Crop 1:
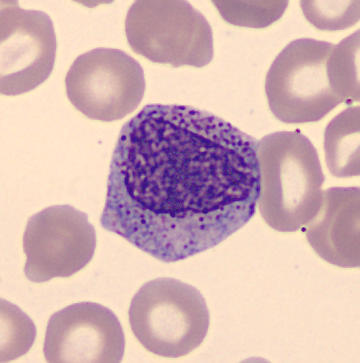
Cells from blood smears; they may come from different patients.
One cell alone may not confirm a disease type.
Myelocyte.
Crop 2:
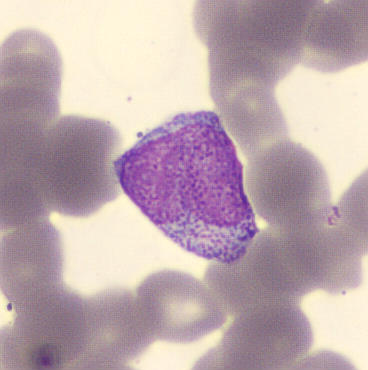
Monoblast.
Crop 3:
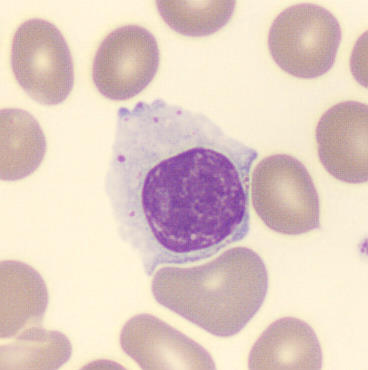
Large granular lymphocyte.
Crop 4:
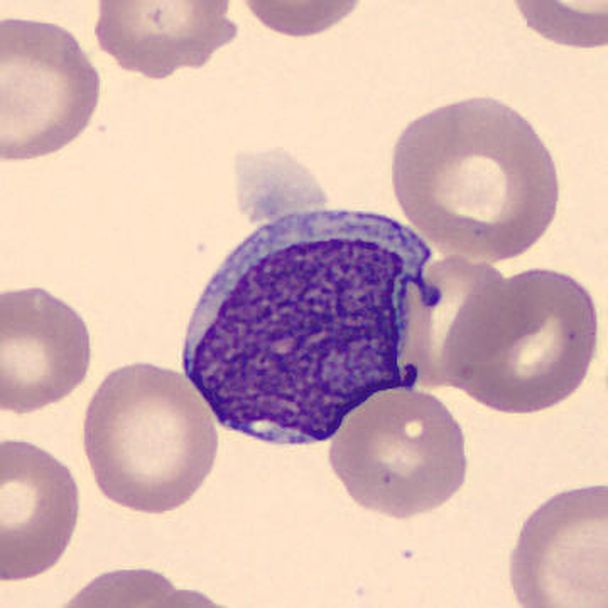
Myeloblast.
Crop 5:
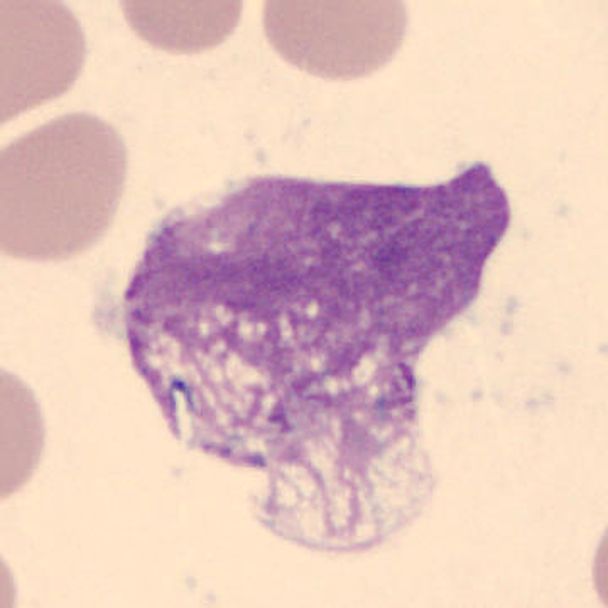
Lysed cell.
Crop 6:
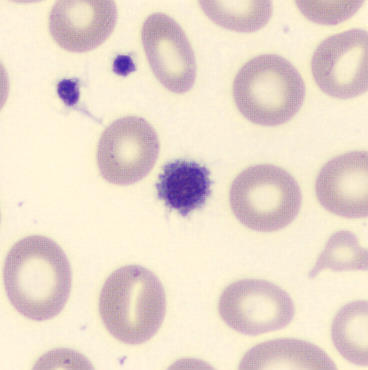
Giant platelet.
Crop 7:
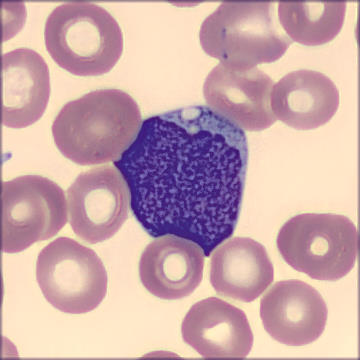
Myeloblast.
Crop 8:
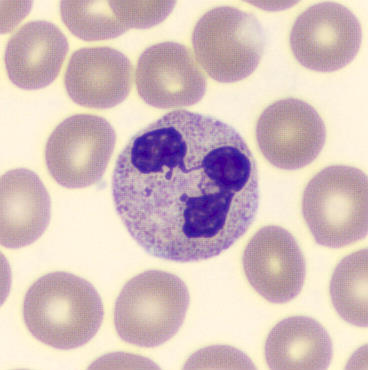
Neutrophil.